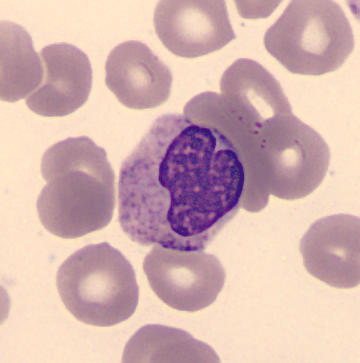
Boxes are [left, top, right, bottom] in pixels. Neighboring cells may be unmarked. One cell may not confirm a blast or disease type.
Microscope photo of a blood film.
Metamyelocyte: [116, 100, 249, 253]